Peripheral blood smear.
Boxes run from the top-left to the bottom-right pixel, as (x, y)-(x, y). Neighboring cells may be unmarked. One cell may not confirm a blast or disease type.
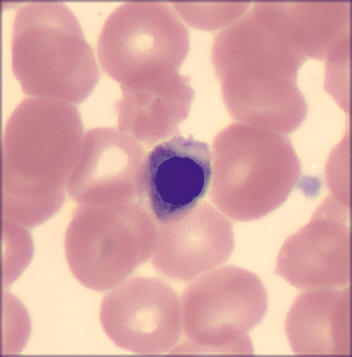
(144, 134)-(210, 223): erythroblast